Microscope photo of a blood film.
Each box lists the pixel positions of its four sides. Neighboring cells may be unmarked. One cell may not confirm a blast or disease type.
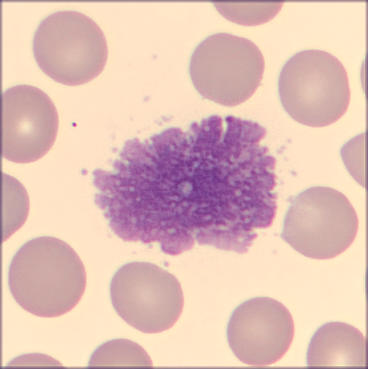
Lysed cell: left=91, top=115, right=279, bottom=258